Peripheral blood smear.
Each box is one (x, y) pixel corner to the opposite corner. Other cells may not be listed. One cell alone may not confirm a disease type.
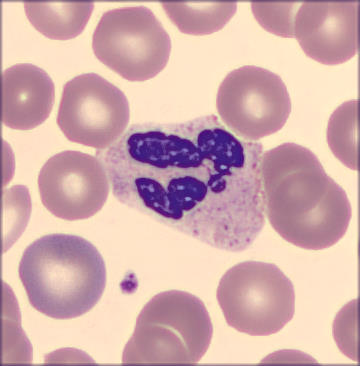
Neutrophil: (105, 112) to (266, 252)